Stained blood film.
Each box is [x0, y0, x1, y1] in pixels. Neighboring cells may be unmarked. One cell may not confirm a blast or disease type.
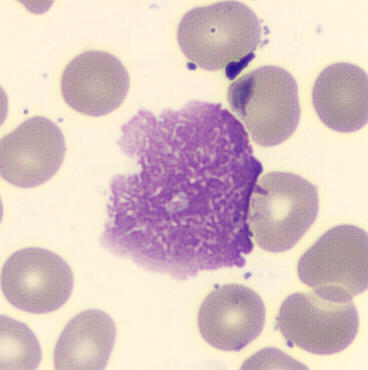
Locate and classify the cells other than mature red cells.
Lysed cell: [97, 100, 264, 279]